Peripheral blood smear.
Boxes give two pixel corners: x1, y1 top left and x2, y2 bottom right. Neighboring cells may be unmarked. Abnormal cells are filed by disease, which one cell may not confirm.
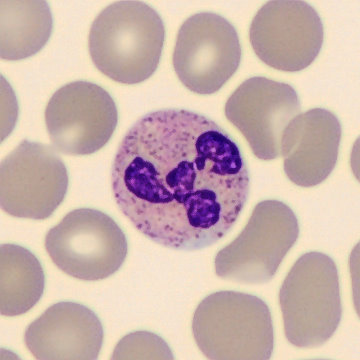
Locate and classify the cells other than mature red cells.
Neutrophil: x1=109 y1=104 x2=251 y2=252